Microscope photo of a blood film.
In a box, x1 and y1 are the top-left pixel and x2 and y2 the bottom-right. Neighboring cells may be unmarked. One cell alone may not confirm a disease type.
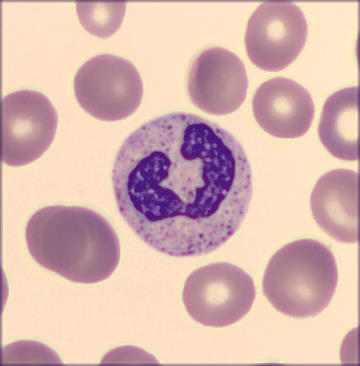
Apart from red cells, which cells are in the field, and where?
Neutrophil: x1=111 y1=110 x2=253 y2=260